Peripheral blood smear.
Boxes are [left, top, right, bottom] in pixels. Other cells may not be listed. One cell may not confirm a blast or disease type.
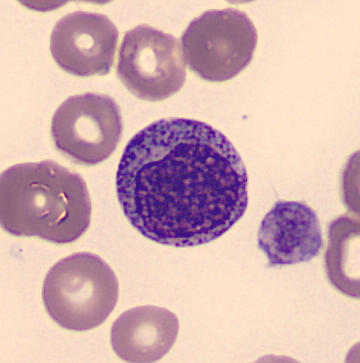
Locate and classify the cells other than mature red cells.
Myelocyte: [113, 115, 252, 250]